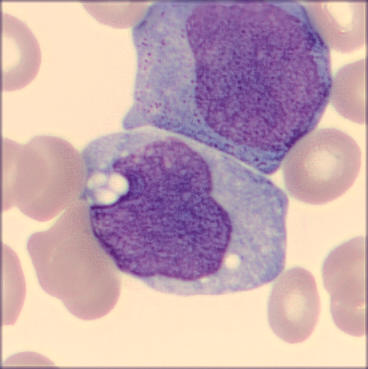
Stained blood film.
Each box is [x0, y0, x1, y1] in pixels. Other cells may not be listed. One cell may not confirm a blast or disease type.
Monoblast: [83, 123, 289, 297]
Monoblast: [128, 4, 329, 172]